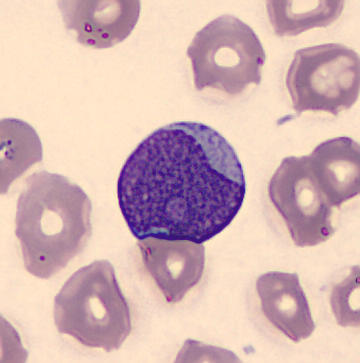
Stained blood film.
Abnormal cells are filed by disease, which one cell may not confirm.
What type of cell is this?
The cell is a myeloblast.